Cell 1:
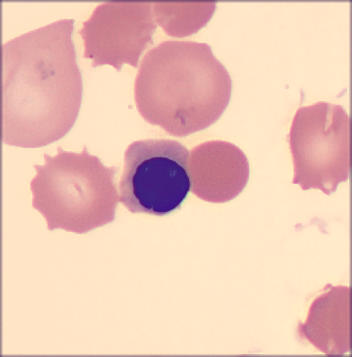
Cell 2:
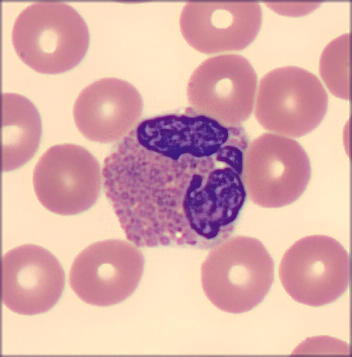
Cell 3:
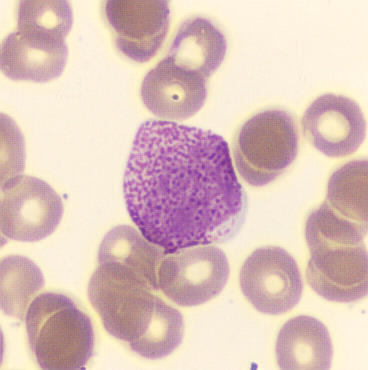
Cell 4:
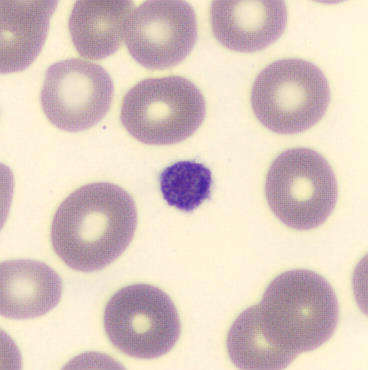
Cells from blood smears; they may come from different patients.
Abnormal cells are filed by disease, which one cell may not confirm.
Cell 1: erythroblast
Cell 2: eosinophil
Cell 3: acute promyelocytic leukemia (AML-M3) cell
Cell 4: giant platelet